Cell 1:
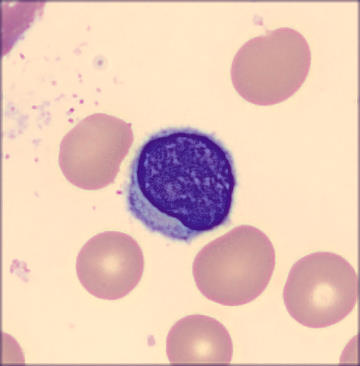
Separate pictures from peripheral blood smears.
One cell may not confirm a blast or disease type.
Lymphocyte.
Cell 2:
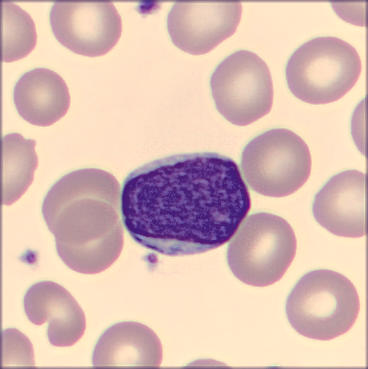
Chronic lymphocytic leukemia cell.